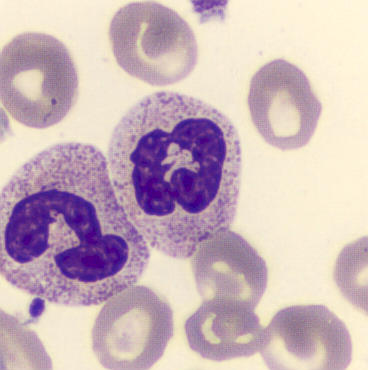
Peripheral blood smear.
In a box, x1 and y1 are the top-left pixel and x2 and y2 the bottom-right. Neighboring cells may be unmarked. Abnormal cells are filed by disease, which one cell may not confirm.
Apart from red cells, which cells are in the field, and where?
Neutrophil: x1=0 y1=141 x2=150 y2=309
Neutrophil: x1=105 y1=89 x2=245 y2=259